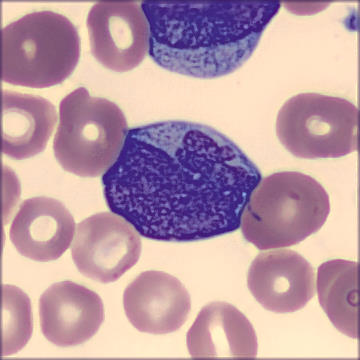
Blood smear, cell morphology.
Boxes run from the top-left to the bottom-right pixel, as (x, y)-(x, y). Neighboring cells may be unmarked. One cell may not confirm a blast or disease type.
(101, 117)-(261, 244): myeloblast